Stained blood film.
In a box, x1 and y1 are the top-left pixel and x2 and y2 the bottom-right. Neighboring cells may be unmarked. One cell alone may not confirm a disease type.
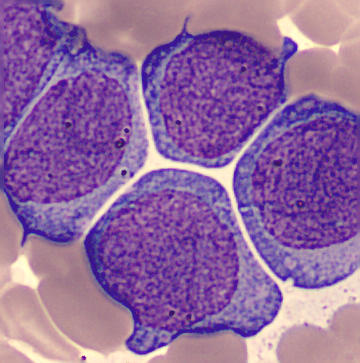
x1=3 y1=44 x2=153 y2=293: monoblast
x1=86 y1=169 x2=275 y2=354: monoblast
x1=137 y1=32 x2=290 y2=203: monoblast
x1=231 y1=95 x2=360 y2=291: monoblast
4 cells are marked: monoblast (4).